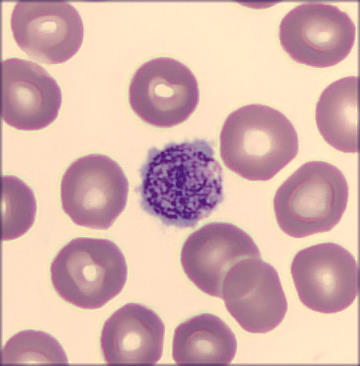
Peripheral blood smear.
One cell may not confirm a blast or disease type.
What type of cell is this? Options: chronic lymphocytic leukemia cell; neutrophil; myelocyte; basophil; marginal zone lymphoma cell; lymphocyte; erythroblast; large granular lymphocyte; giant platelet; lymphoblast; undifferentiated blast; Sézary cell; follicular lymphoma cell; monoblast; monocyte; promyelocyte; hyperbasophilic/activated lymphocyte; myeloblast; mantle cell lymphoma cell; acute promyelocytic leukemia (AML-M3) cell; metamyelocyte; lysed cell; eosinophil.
This is a giant platelet.